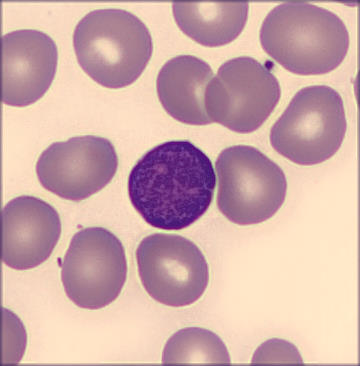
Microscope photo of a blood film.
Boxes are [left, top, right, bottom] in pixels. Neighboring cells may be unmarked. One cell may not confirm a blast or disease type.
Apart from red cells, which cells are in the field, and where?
Follicular lymphoma cell: [125, 137, 216, 230]